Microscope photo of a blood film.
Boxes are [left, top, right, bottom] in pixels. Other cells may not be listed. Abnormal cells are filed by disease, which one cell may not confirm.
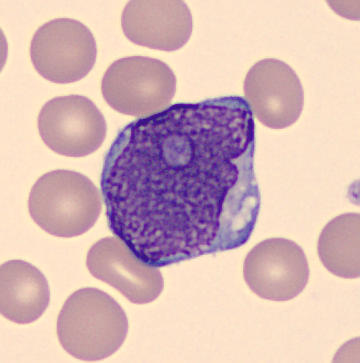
[97, 97, 260, 269]: lymphoblast